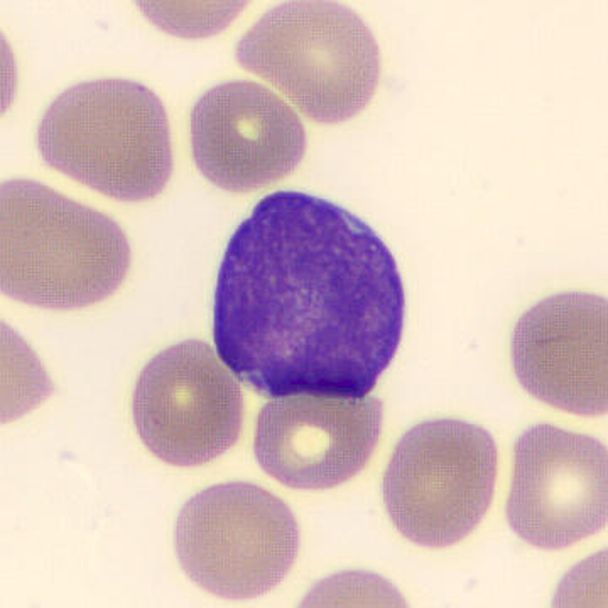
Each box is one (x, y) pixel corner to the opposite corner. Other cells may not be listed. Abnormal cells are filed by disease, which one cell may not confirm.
Microscope photo of a blood film.
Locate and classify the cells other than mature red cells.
Undifferentiated blast: (207, 186) to (410, 405)